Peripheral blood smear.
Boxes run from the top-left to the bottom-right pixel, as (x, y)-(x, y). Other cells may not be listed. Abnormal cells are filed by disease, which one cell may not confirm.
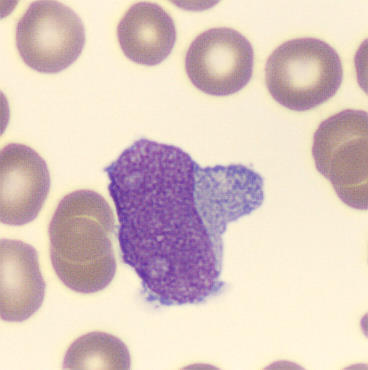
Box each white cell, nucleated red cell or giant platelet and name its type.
Undifferentiated blast: (103, 135)-(258, 313)